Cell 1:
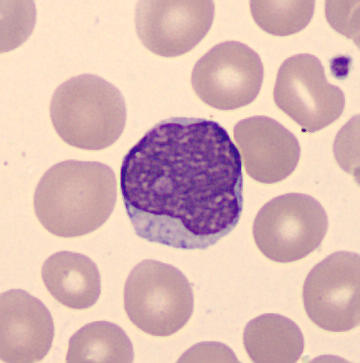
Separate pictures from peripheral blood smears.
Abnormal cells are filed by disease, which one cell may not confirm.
Mantle cell lymphoma cell.
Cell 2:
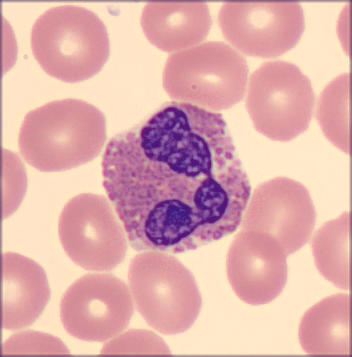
Eosinophil.